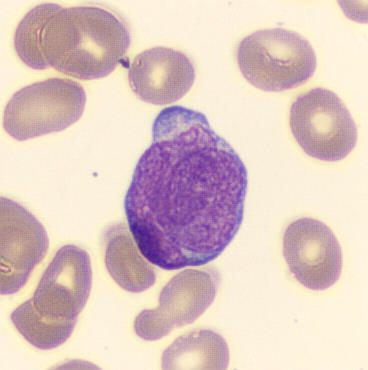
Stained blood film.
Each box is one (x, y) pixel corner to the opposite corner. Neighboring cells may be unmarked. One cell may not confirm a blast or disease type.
(120, 104) to (254, 274): acute promyelocytic leukemia (AML-M3) cell